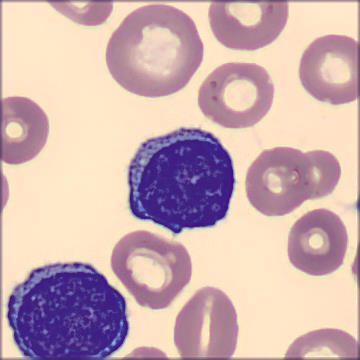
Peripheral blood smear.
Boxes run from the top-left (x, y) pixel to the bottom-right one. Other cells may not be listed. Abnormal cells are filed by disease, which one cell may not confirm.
Lymphocyte: (10, 232) to (150, 360)
Lymphocyte: (126, 125) to (237, 233)